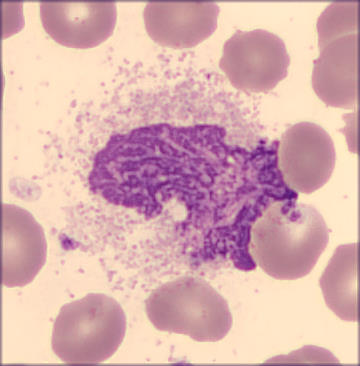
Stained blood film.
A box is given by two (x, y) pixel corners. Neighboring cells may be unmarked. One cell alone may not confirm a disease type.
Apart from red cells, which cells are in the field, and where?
Lysed cell: (54, 54)-(293, 291)